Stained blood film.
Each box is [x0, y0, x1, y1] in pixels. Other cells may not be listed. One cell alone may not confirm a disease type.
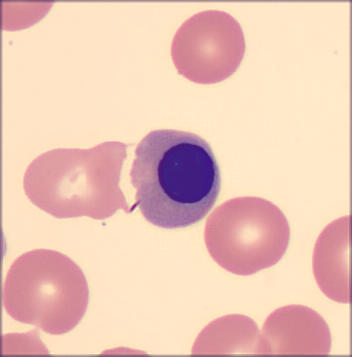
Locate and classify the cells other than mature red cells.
Erythroblast: [130, 128, 221, 229]